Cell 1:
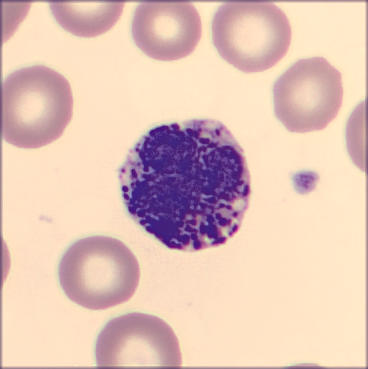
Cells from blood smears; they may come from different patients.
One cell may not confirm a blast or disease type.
Basophil.
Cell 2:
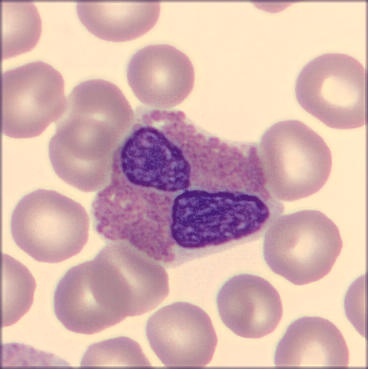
Eosinophil.
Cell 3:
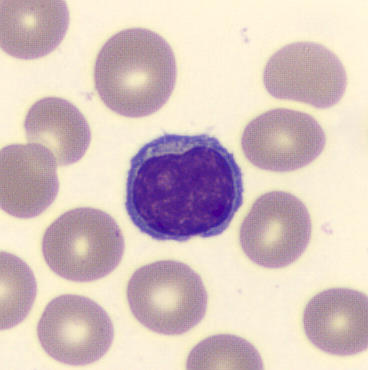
Lymphocyte.
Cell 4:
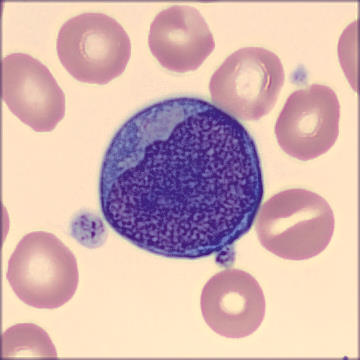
Myeloblast.